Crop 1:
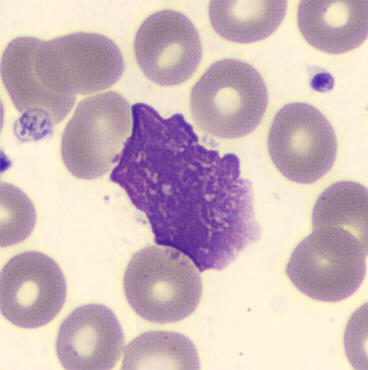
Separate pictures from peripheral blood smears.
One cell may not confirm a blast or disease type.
Lysed cell.
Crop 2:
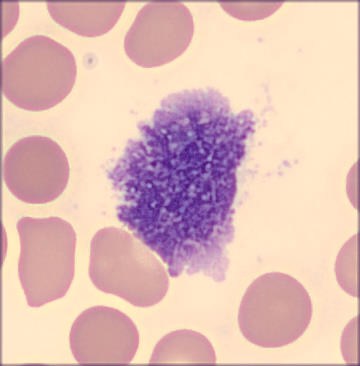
Lysed cell.
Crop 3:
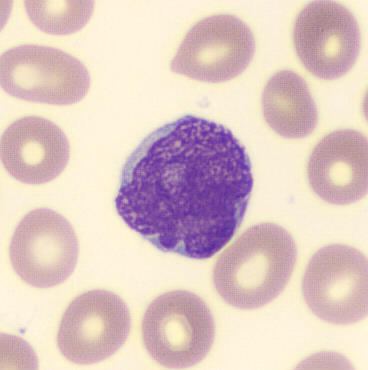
Mantle cell lymphoma cell.
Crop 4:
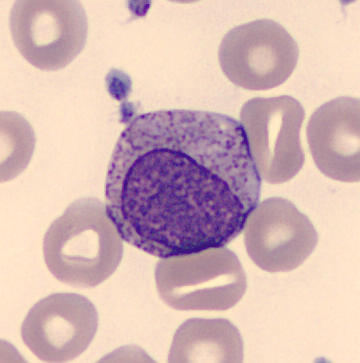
Myelocyte.